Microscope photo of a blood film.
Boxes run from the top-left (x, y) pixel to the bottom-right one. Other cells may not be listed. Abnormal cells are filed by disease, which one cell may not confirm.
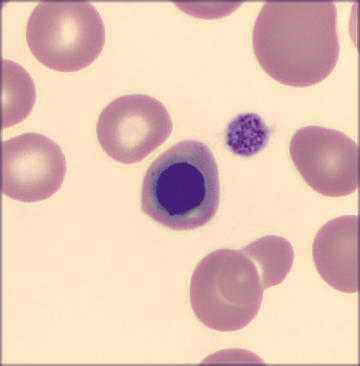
Erythroblast: (138, 139) to (222, 231)